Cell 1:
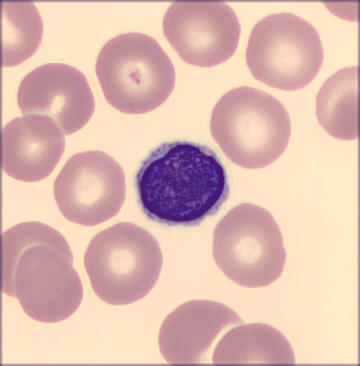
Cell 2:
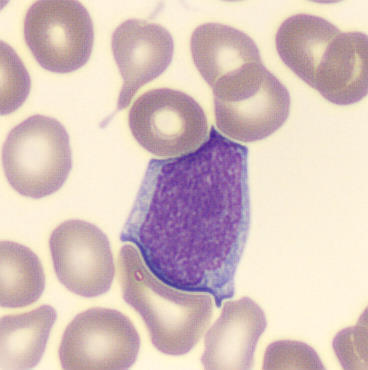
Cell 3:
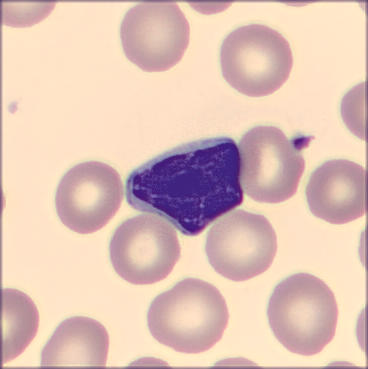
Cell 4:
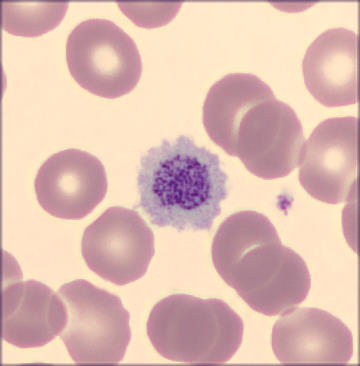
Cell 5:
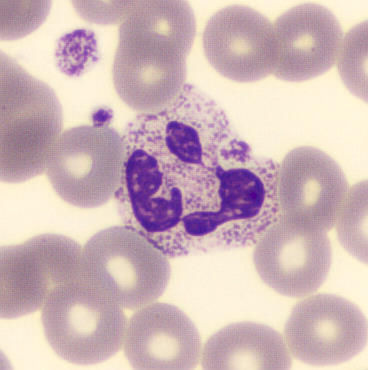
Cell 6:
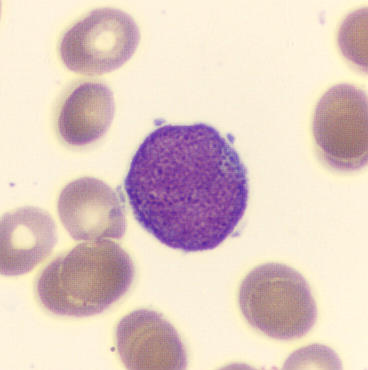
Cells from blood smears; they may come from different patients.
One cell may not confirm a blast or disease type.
Cell 1: lymphocyte
Cell 2: undifferentiated blast
Cell 3: chronic lymphocytic leukemia cell
Cell 4: giant platelet
Cell 5: neutrophil
Cell 6: acute promyelocytic leukemia (AML-M3) cell